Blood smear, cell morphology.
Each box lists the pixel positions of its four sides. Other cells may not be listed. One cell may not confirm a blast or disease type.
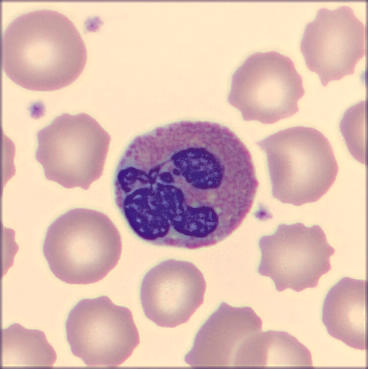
Eosinophil: left=112, top=118, right=259, bottom=252